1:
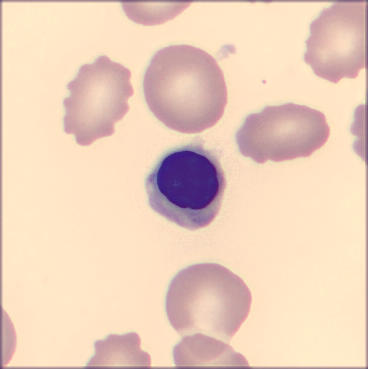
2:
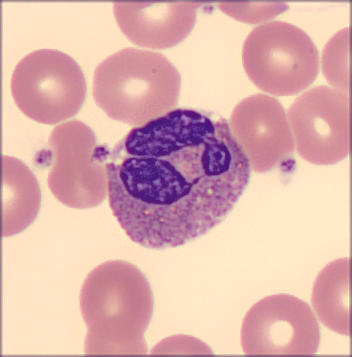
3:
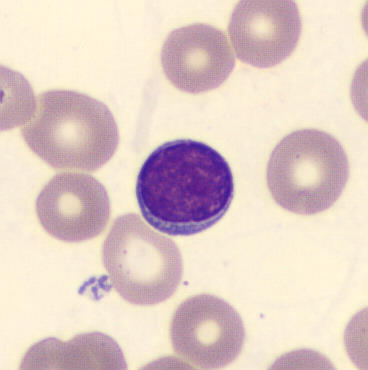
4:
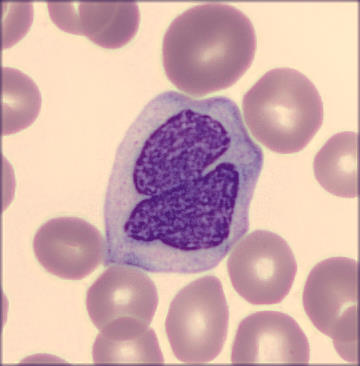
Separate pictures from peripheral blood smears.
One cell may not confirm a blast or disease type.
1: erythroblast
2: eosinophil
3: lymphocyte
4: monocyte